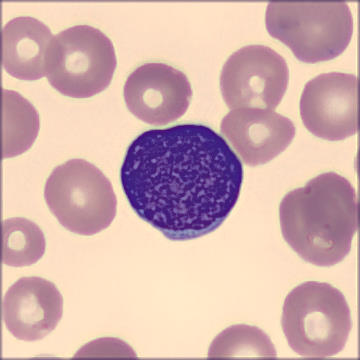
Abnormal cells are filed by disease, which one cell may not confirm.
Blood smear, cell morphology.
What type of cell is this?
Undifferentiated blast.